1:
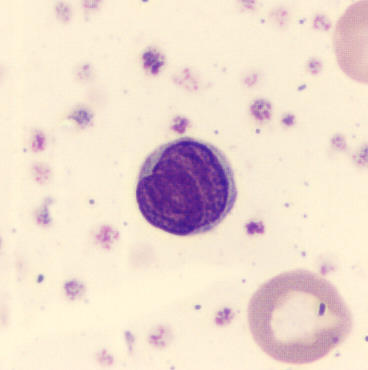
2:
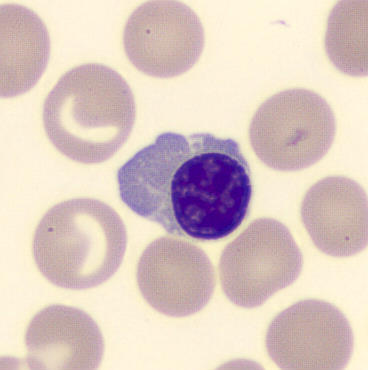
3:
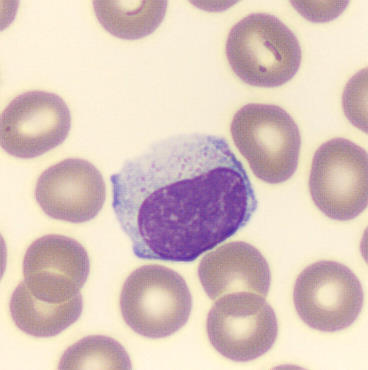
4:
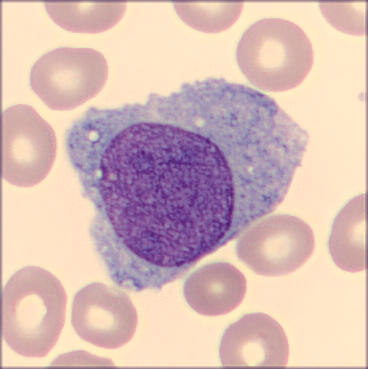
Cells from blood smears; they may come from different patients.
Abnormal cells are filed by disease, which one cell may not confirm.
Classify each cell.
1: Sézary cell
2: erythroblast
3: large granular lymphocyte
4: monoblast